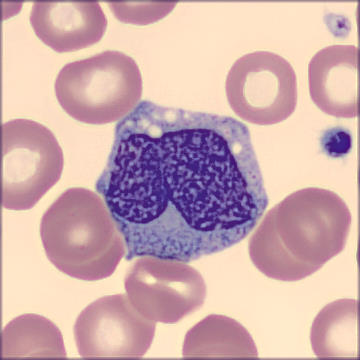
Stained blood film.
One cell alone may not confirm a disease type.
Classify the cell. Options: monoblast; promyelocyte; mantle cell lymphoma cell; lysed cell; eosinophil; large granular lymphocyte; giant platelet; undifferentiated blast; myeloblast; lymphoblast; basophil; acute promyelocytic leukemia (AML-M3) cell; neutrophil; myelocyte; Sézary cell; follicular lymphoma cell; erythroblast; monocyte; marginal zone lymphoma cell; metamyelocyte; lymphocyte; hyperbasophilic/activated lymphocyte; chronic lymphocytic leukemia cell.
Monocyte.